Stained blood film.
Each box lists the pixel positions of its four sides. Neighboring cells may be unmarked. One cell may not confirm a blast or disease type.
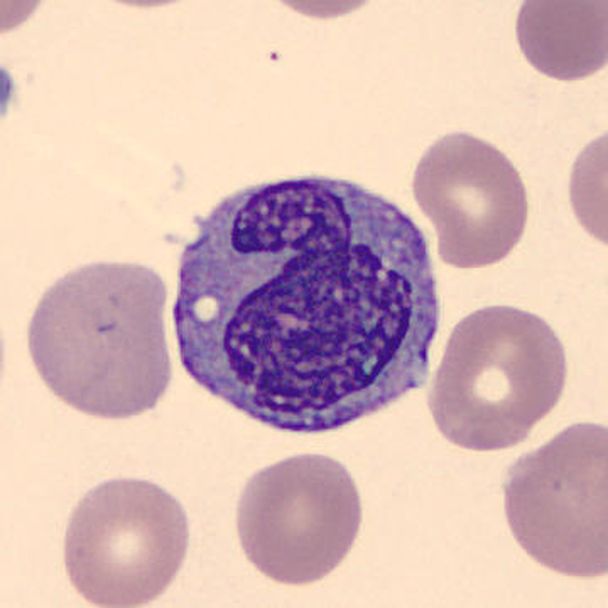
left=174, top=171, right=442, bottom=433: monocyte